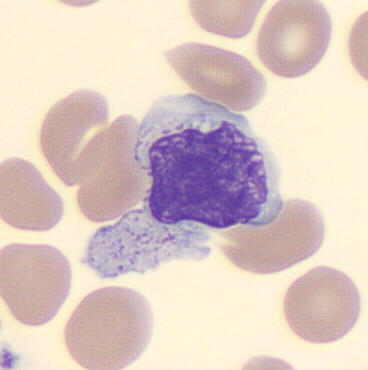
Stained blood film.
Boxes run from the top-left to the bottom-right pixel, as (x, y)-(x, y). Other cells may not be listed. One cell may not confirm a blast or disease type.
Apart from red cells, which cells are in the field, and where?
Large granular lymphocyte: (111, 88)-(280, 267)